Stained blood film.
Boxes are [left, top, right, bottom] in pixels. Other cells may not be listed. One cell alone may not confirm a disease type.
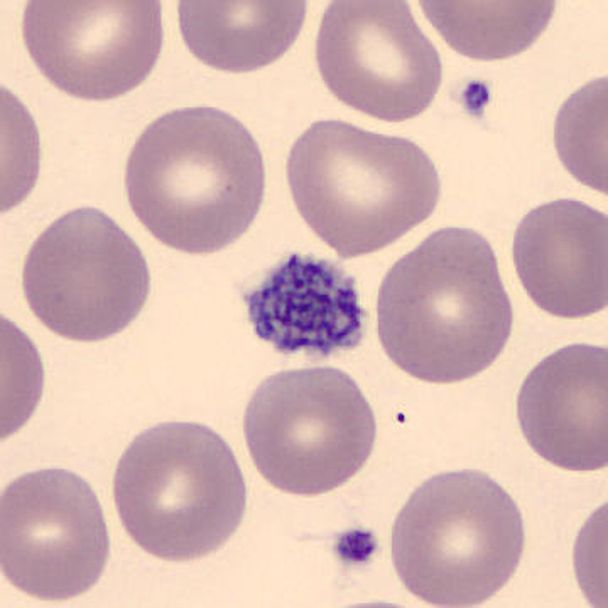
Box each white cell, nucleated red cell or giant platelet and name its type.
Giant platelet: [238, 244, 386, 376]